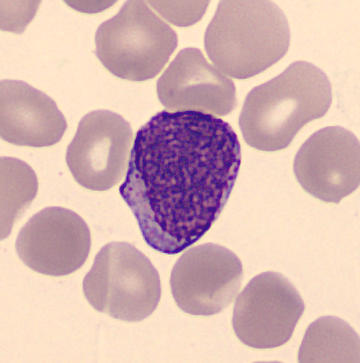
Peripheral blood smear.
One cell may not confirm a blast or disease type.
Classified as a myelocyte.